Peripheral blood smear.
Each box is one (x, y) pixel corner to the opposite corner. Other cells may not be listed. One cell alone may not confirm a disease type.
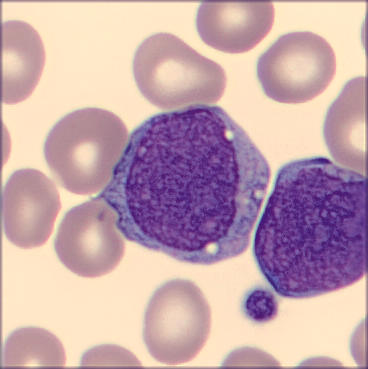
Myeloblast: (101, 104) to (269, 266)
Myeloblast: (251, 155) to (366, 299)